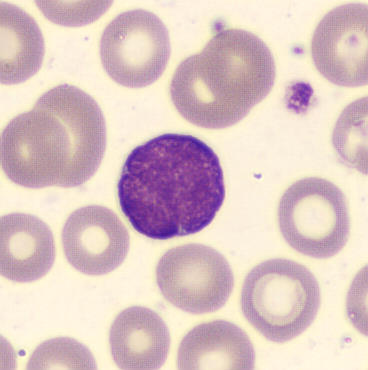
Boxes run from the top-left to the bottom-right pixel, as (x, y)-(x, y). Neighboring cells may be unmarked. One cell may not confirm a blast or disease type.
Peripheral blood smear.
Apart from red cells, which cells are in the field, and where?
Mantle cell lymphoma cell: (115, 130)-(227, 242)